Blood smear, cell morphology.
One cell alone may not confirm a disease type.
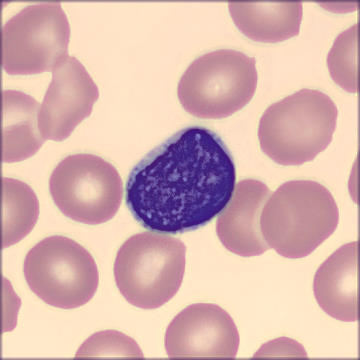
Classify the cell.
Chronic lymphocytic leukemia cell.